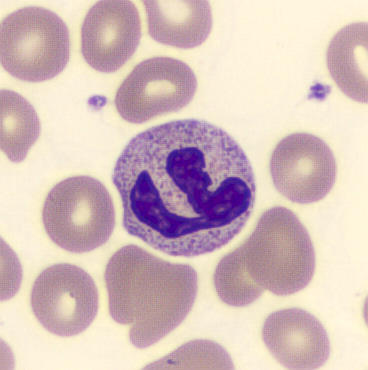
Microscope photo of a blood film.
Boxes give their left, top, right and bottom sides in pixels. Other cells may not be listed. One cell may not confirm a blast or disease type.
Neutrophil: left=110, top=116, right=257, bottom=261